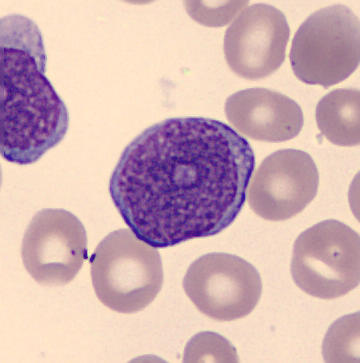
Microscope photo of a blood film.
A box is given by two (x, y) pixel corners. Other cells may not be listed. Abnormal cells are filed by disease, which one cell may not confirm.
(106, 114)-(256, 250): lymphoblast